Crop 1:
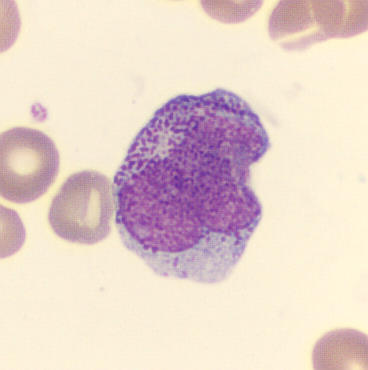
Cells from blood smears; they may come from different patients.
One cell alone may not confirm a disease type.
Acute promyelocytic leukemia (AML-M3) cell.
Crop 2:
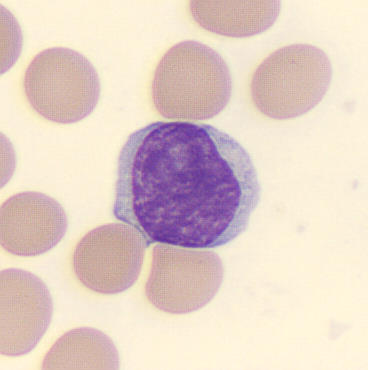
Mantle cell lymphoma cell.
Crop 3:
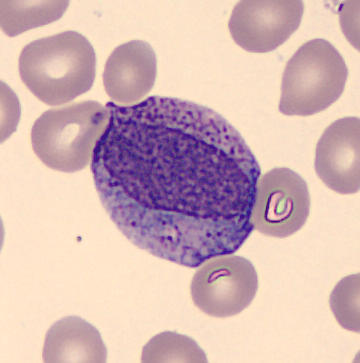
Promyelocyte.
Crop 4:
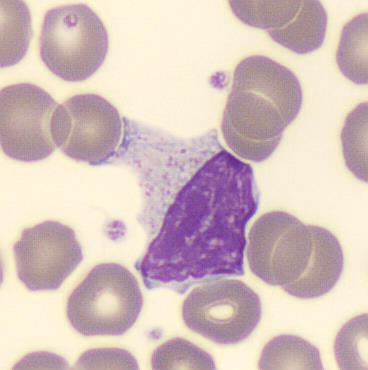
Large granular lymphocyte.